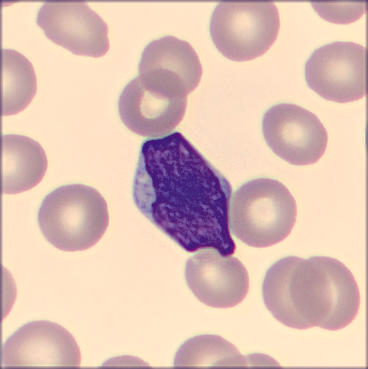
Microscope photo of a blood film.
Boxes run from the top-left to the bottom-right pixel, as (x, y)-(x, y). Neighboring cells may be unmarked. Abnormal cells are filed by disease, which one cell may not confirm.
(129, 129)-(234, 257): chronic lymphocytic leukemia cell